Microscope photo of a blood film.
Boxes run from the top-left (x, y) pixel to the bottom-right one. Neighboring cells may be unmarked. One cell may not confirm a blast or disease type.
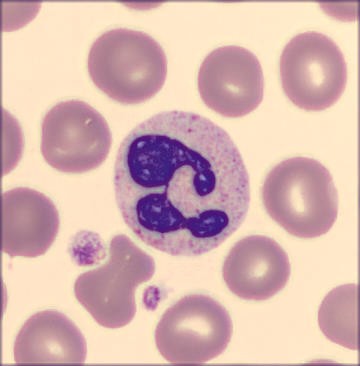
Neutrophil: (112, 107) to (251, 257)